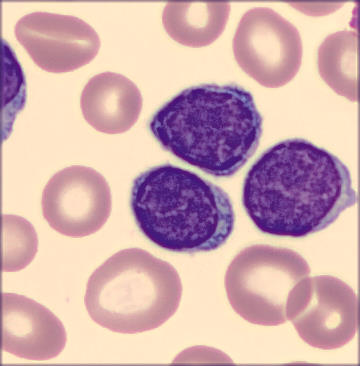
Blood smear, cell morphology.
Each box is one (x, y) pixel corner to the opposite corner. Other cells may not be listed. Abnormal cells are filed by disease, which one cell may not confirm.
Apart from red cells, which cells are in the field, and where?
Chronic lymphocytic leukemia cell: (128, 162) to (236, 254)
Chronic lymphocytic leukemia cell: (148, 79) to (263, 177)
Chronic lymphocytic leukemia cell: (241, 136) to (352, 239)
3 cells are marked: chronic lymphocytic leukemia cell (3).